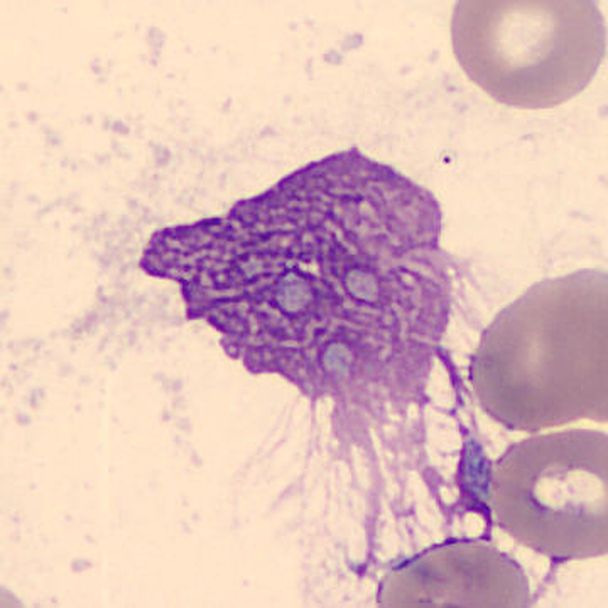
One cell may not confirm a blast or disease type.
Blood smear, cell morphology.
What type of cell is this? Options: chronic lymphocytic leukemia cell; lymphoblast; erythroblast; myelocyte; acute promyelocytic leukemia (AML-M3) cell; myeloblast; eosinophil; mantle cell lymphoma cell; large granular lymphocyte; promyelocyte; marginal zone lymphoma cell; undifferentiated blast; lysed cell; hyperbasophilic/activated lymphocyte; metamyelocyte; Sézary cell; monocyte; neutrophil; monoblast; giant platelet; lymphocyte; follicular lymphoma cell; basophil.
Lysed cell.